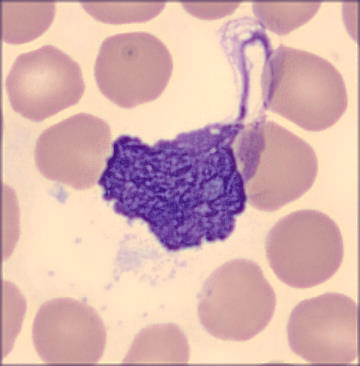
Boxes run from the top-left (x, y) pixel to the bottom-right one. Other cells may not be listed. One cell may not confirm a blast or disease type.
Microscope photo of a blood film.
(97, 122) to (250, 252): lysed cell